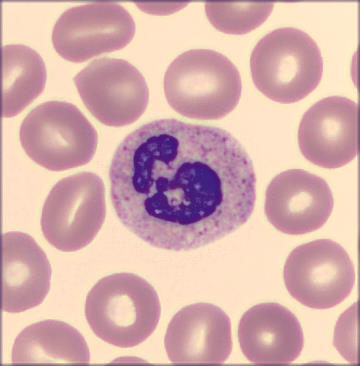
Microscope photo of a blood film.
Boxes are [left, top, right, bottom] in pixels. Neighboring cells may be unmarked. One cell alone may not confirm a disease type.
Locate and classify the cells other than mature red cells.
Neutrophil: [107, 116, 256, 254]